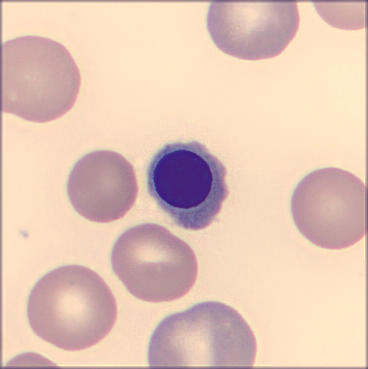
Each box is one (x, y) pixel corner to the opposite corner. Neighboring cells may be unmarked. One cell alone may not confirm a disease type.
Stained blood film.
Erythroblast: (145, 137) to (229, 230)